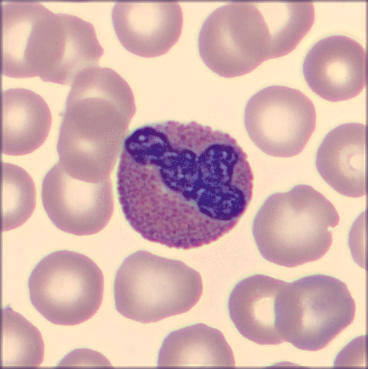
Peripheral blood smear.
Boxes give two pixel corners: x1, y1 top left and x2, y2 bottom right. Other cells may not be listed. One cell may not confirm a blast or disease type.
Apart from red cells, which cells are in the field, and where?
Eosinophil: x1=115 y1=116 x2=254 y2=250